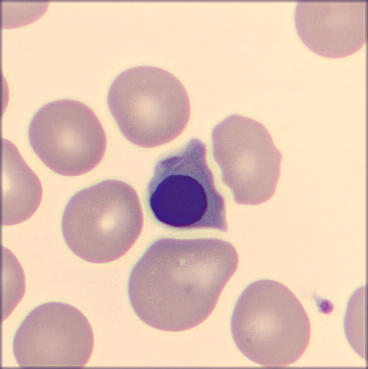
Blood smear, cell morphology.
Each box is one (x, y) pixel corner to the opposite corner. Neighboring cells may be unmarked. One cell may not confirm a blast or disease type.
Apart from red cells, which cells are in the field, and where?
Erythroblast: (144, 139) to (225, 234)